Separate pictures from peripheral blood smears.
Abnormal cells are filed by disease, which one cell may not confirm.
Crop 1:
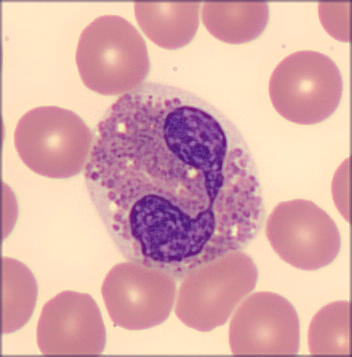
Eosinophil.
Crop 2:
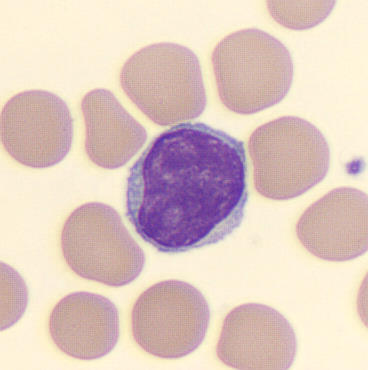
Mantle cell lymphoma cell.
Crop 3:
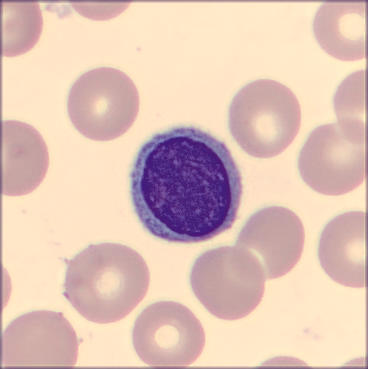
Chronic lymphocytic leukemia cell.
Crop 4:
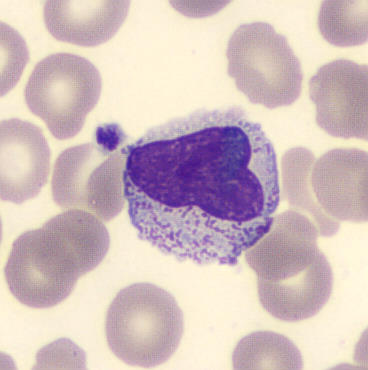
Large granular lymphocyte.